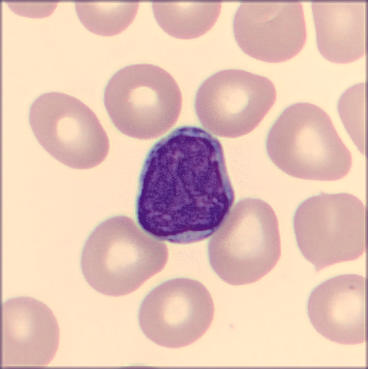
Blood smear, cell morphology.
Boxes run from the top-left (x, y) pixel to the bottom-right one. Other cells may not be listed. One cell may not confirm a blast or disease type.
(134, 125) to (234, 245): lymphocyte